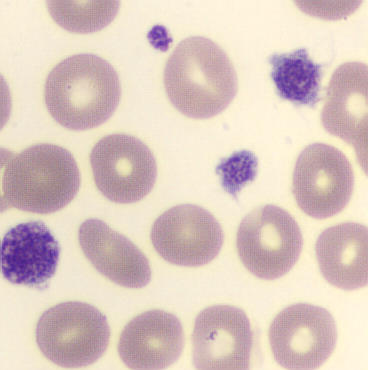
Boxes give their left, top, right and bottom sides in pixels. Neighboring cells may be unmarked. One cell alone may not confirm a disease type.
Blood smear, cell morphology.
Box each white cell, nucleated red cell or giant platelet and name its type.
Giant platelet: left=0, top=218, right=63, bottom=292